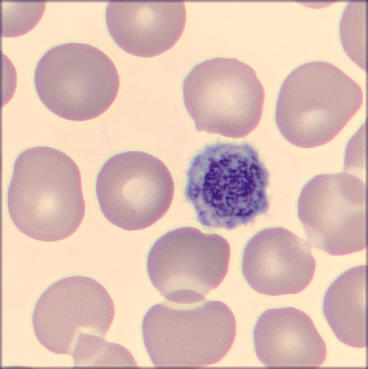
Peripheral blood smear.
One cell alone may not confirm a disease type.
This is a giant platelet.